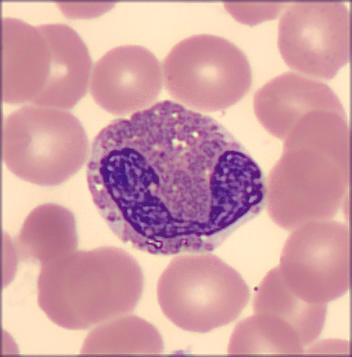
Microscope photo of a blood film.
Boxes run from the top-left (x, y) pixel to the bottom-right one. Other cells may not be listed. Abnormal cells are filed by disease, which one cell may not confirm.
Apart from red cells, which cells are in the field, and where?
Eosinophil: (85, 97) to (262, 257)